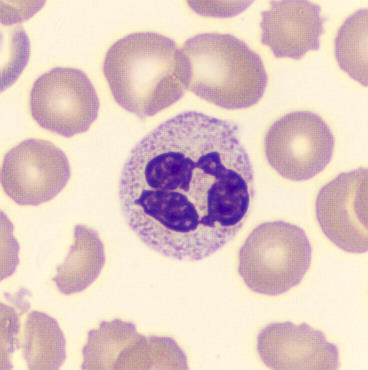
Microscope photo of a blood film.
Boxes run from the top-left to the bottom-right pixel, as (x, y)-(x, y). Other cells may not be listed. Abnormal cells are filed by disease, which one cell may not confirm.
(116, 108)-(258, 264): neutrophil